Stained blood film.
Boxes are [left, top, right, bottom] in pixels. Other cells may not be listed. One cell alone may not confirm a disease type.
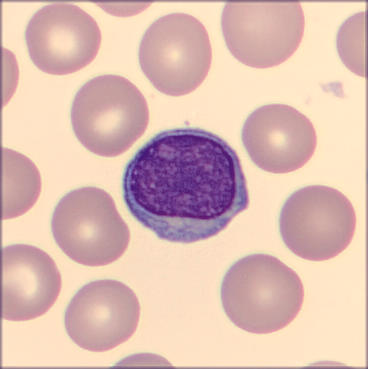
[121, 125, 250, 244]: lymphocyte